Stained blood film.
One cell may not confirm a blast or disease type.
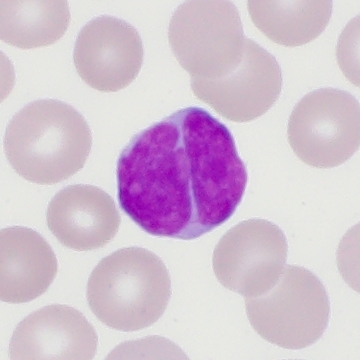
The cell is a follicular lymphoma cell.